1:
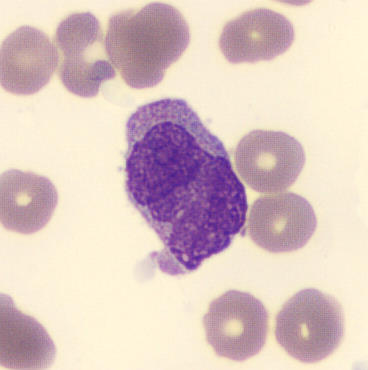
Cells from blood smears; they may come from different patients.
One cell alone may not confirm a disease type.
Acute promyelocytic leukemia (AML-M3) cell.
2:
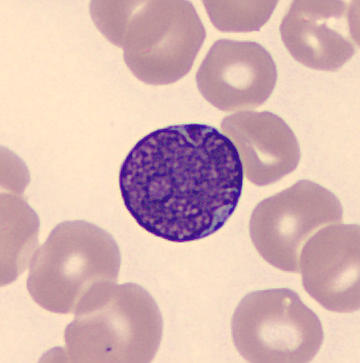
Mantle cell lymphoma cell.
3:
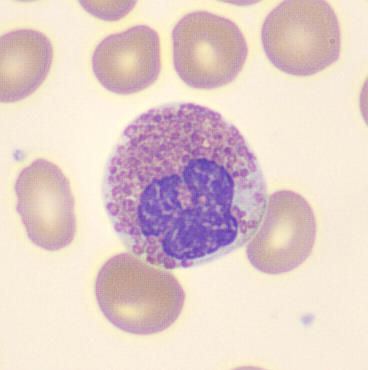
Eosinophil.
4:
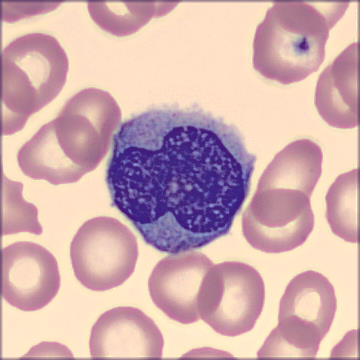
Monocyte.